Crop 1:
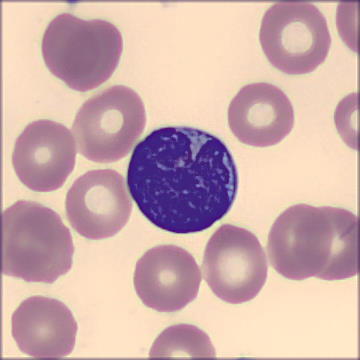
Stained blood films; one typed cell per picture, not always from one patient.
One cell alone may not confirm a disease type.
Undifferentiated blast.
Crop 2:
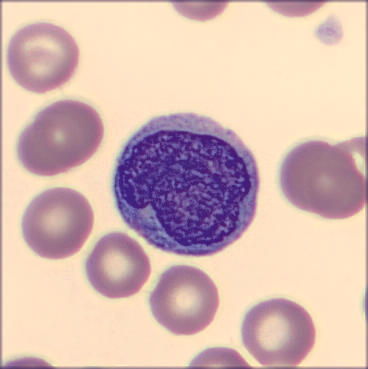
Monocyte.